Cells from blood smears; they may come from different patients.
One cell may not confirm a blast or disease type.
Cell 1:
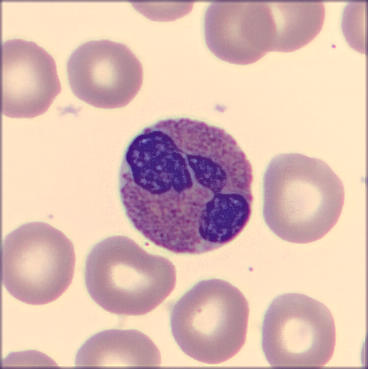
Eosinophil.
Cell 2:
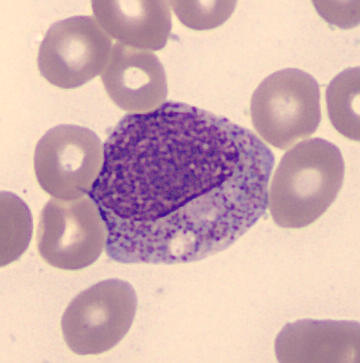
Promyelocyte.
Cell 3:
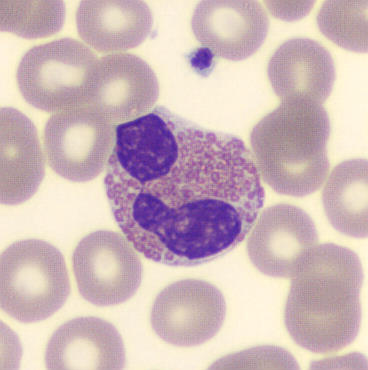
Eosinophil.
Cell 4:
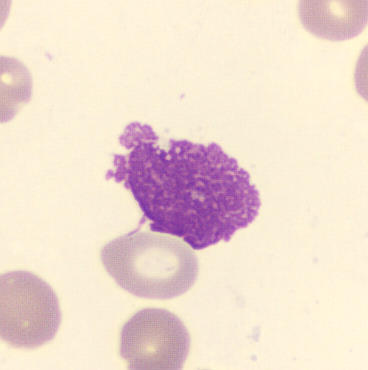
Lysed cell.
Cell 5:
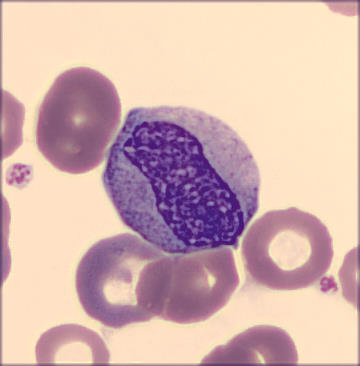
Metamyelocyte.
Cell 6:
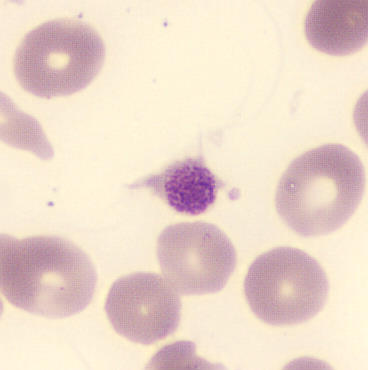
Giant platelet.